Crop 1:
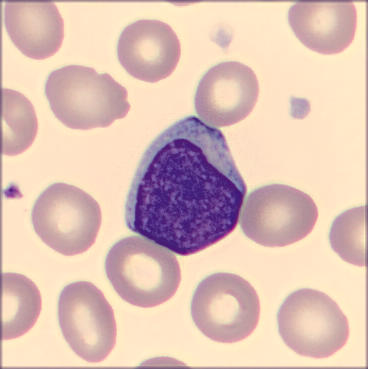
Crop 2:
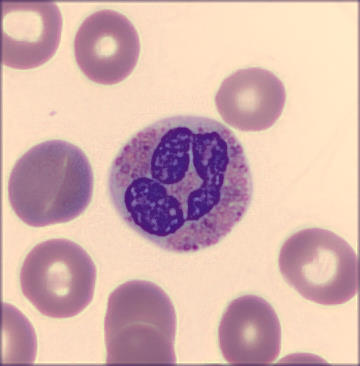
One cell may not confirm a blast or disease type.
Separate pictures from peripheral blood smears.
Crop 1: chronic lymphocytic leukemia cell
Crop 2: eosinophil